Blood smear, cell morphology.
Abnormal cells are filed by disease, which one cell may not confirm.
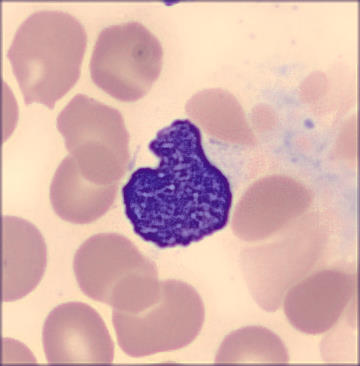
This is a lysed cell.